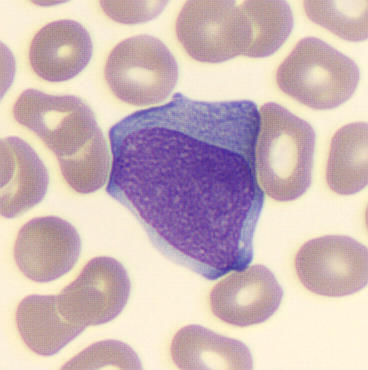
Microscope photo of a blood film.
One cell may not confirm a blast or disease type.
Cell type: undifferentiated blast.